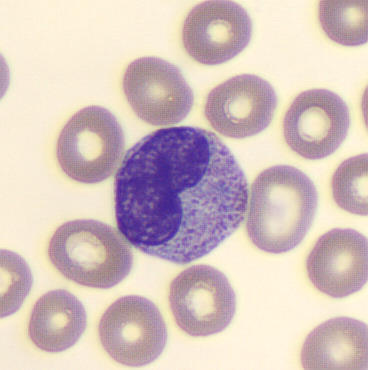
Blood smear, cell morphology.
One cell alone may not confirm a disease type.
Cell type: metamyelocyte.